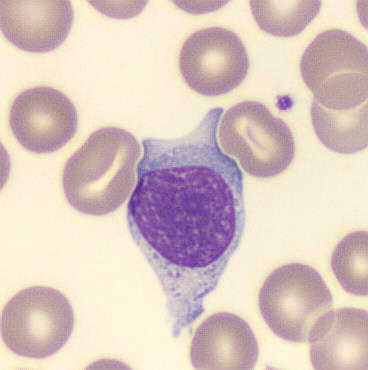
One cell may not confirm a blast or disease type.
Microscope photo of a blood film.
Classified as a large granular lymphocyte.